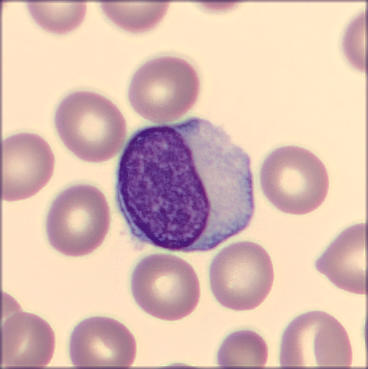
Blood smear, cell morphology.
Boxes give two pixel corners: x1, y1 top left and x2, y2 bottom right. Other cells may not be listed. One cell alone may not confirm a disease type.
x1=111 y1=117 x2=256 y2=255: hyperbasophilic/activated lymphocyte